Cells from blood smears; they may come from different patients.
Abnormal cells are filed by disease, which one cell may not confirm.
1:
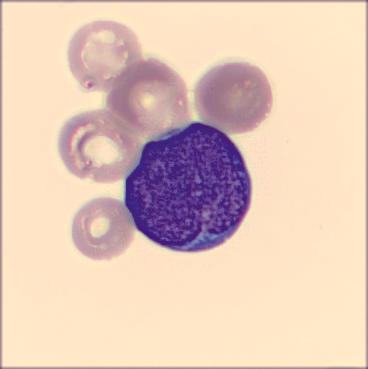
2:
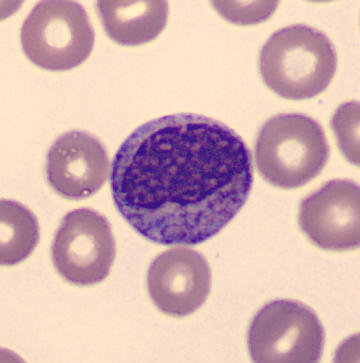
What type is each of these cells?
1: lymphoblast
2: metamyelocyte